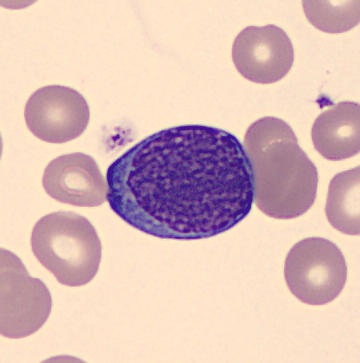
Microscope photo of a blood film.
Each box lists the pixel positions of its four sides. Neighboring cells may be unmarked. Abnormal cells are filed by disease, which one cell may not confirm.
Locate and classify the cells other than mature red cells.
Lymphoblast: left=104, top=121, right=257, bottom=243